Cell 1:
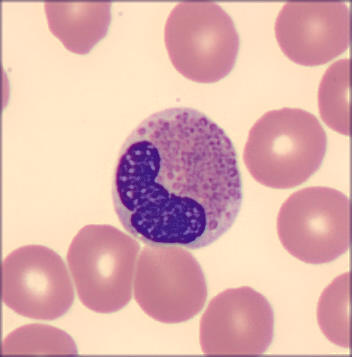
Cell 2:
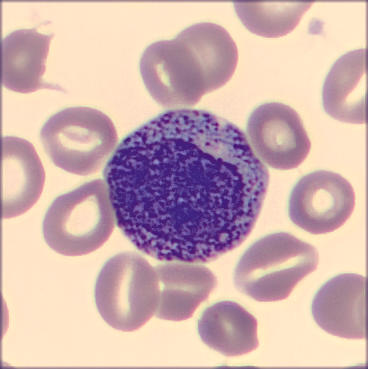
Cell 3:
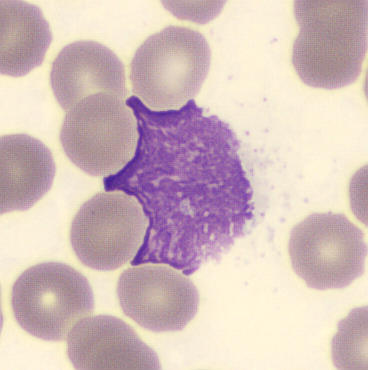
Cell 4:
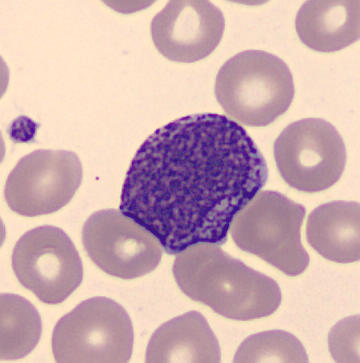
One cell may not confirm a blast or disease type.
Stained blood films; one typed cell per picture, not always from one patient.
Cell 1: eosinophil
Cell 2: myelocyte
Cell 3: lysed cell
Cell 4: promyelocyte